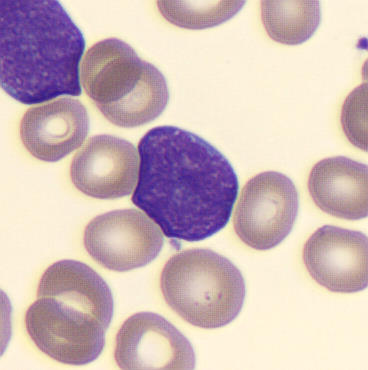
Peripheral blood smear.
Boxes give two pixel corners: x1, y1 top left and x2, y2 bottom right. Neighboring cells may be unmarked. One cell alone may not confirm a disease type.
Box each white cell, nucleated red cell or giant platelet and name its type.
Lymphoblast: x1=0 y1=0 x2=86 y2=105
Lymphoblast: x1=130 y1=121 x2=242 y2=244